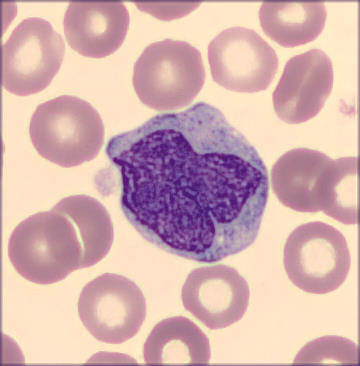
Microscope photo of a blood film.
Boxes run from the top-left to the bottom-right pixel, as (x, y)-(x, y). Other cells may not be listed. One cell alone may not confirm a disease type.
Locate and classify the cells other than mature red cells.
Monocyte: (103, 102)-(272, 264)